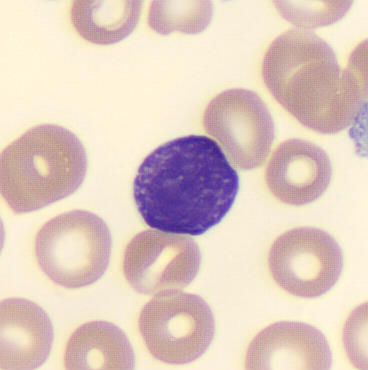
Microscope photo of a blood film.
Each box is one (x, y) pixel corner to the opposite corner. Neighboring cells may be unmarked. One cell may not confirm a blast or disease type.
Lymphoblast: (130, 132) to (242, 237)